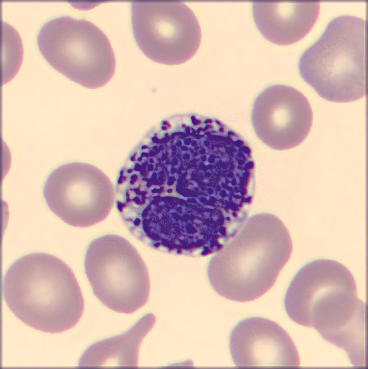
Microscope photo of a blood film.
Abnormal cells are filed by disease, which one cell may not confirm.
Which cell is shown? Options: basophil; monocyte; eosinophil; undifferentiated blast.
The cell is a basophil.